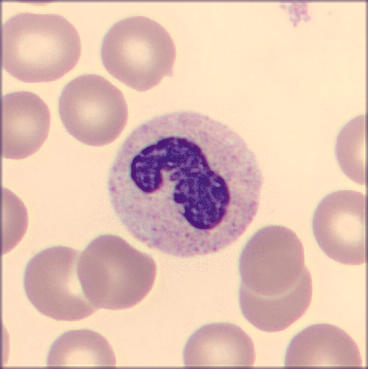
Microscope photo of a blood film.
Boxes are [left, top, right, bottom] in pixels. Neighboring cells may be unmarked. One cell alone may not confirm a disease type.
[106, 106, 260, 260]: neutrophil